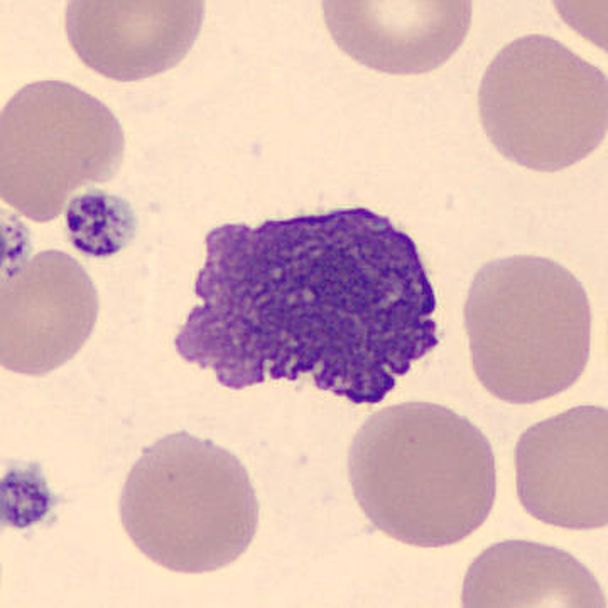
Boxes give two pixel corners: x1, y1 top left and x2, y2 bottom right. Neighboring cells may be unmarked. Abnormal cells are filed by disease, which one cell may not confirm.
Stained blood film.
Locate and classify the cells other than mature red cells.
Lysed cell: x1=175 y1=202 x2=438 y2=404